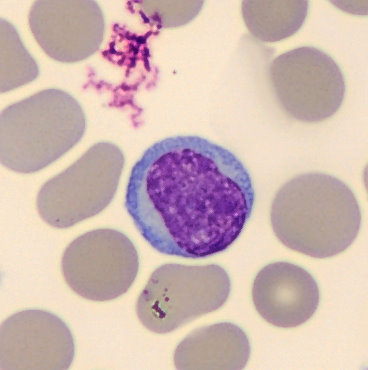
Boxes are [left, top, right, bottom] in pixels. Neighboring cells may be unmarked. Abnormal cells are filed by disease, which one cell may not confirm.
Peripheral blood smear.
[123, 131, 258, 263]: lymphocyte